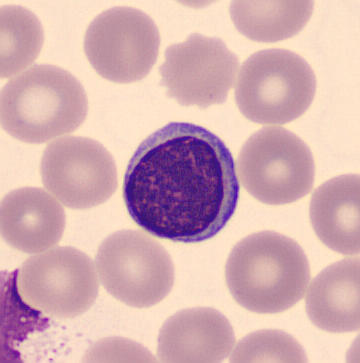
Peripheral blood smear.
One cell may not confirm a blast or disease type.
Cell type: chronic lymphocytic leukemia cell.